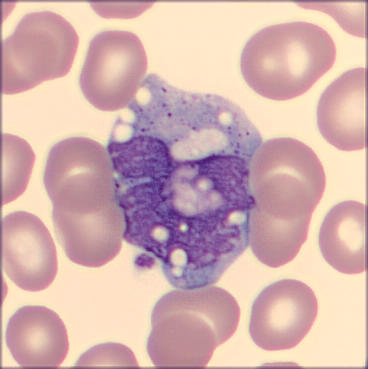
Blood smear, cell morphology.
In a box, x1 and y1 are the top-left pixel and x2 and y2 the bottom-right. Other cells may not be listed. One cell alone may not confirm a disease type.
Monocyte: x1=103 y1=73 x2=262 y2=291